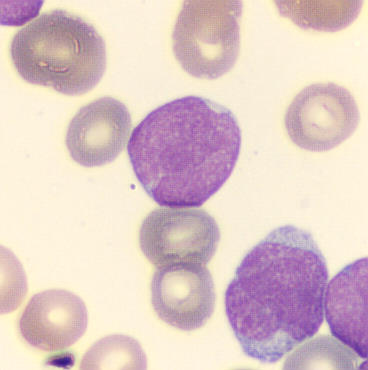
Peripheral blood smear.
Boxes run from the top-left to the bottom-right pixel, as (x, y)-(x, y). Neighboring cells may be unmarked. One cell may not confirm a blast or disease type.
Lymphoblast: (126, 91)-(245, 211)
Lymphoblast: (219, 229)-(321, 369)